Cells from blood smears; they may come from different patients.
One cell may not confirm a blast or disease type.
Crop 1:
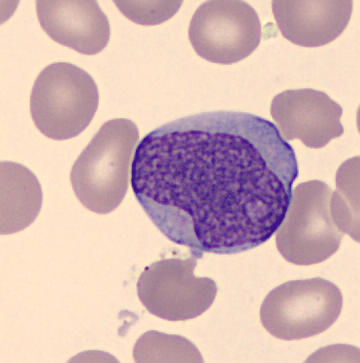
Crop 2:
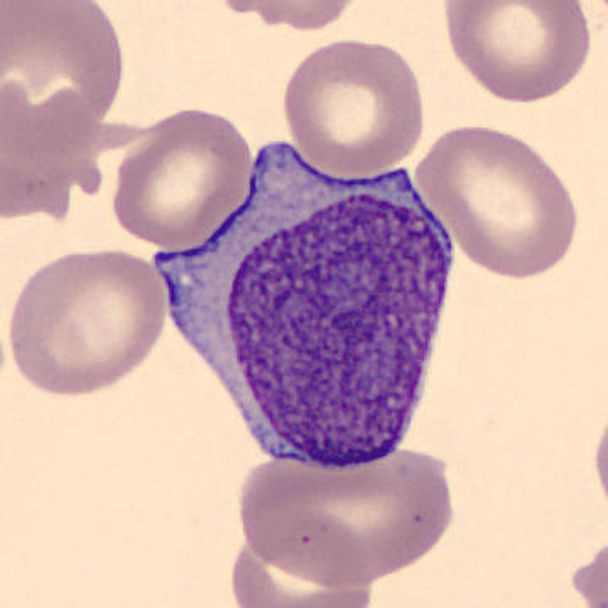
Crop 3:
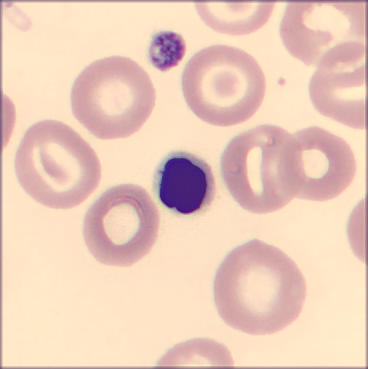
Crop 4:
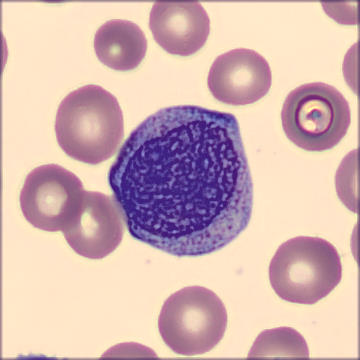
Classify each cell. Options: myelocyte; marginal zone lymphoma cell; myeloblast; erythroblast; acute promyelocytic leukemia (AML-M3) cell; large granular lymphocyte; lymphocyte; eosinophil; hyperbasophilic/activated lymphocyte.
Crop 1: hyperbasophilic/activated lymphocyte
Crop 2: myeloblast
Crop 3: erythroblast
Crop 4: acute promyelocytic leukemia (AML-M3) cell